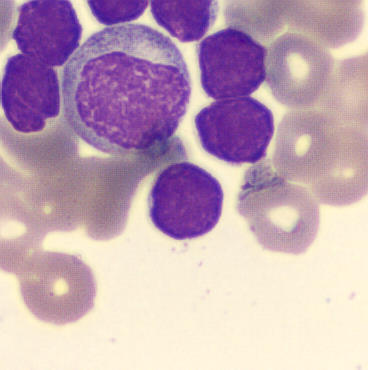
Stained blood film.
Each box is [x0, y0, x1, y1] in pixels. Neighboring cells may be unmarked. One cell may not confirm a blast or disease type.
Follicular lymphoma cell: [0, 43, 37, 125]
Myelocyte: [61, 22, 172, 150]
Follicular lymphoma cell: [145, 161, 225, 240]
Follicular lymphoma cell: [192, 95, 275, 164]
Follicular lymphoma cell: [195, 28, 270, 100]
5 cells are marked: follicular lymphoma cell (4) and myelocyte (1).